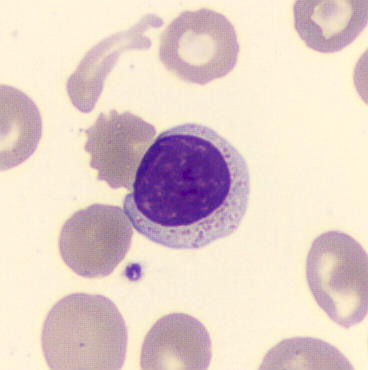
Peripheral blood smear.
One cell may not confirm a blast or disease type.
Classified as a large granular lymphocyte.